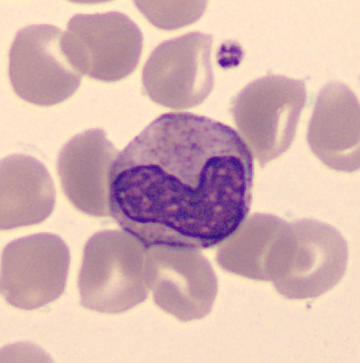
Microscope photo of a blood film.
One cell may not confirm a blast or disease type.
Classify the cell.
Metamyelocyte.